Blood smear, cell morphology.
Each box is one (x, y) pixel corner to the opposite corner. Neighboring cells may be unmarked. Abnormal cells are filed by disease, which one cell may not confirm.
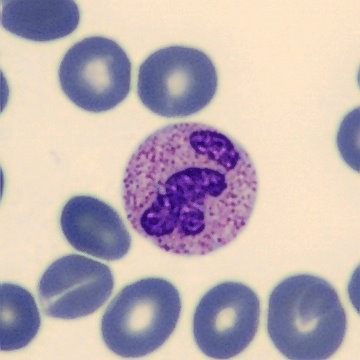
(119, 118) to (260, 259): neutrophil